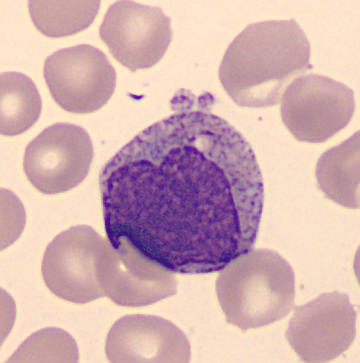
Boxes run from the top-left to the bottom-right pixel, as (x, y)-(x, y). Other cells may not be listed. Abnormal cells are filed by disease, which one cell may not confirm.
Microscope photo of a blood film.
Myelocyte: (96, 104)-(264, 278)